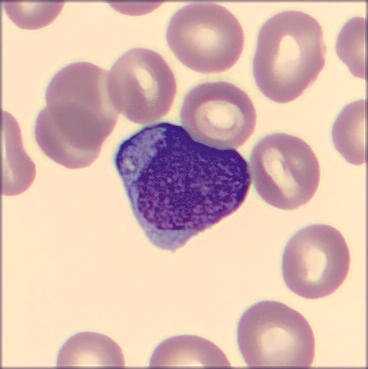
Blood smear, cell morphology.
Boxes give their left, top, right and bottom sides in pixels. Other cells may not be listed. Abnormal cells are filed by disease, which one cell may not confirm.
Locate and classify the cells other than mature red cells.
Undifferentiated blast: left=111, top=120, right=250, bottom=252